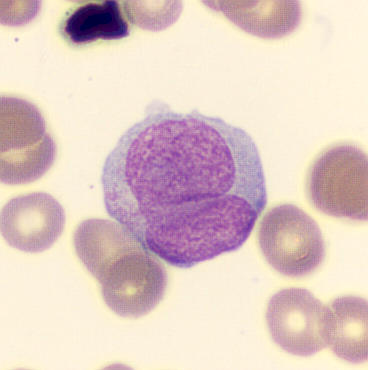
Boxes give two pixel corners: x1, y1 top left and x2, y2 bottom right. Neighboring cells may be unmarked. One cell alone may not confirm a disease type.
Blood smear, cell morphology.
Acute promyelocytic leukemia (AML-M3) cell: x1=98 y1=104 x2=270 y2=269